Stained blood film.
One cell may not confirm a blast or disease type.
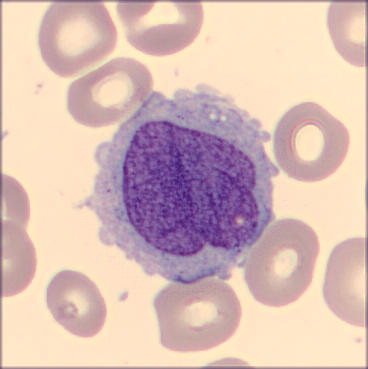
Classified as a monoblast.